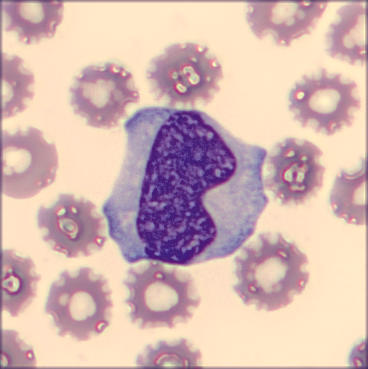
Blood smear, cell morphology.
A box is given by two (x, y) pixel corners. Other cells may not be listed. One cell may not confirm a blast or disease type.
Hyperbasophilic/activated lymphocyte: (100, 105)-(267, 267)